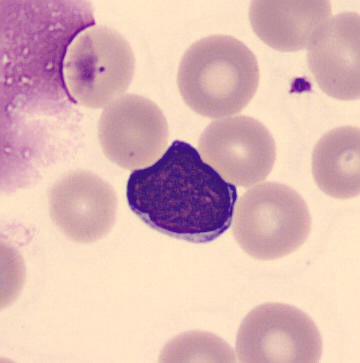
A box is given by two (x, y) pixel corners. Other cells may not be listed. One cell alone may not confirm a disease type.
Stained blood film.
Chronic lymphocytic leukemia cell: (125, 139)-(236, 244)